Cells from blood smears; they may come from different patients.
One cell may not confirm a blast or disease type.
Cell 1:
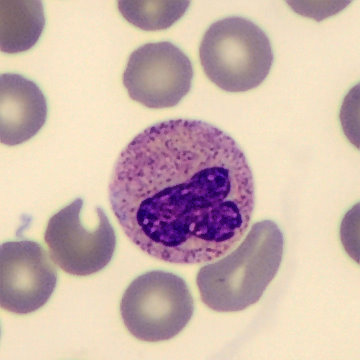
Neutrophil.
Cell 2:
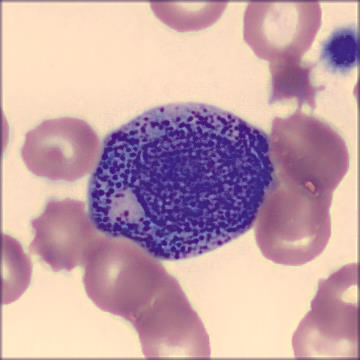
Promyelocyte.
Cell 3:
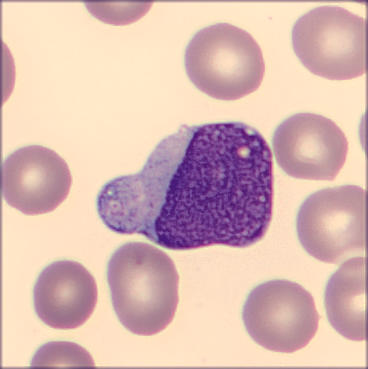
Monoblast.